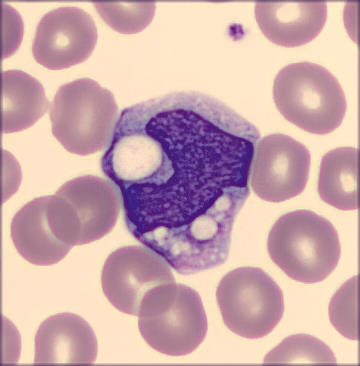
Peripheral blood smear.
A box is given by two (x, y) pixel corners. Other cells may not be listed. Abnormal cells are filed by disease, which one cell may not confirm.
Monocyte: (100, 88)-(260, 276)